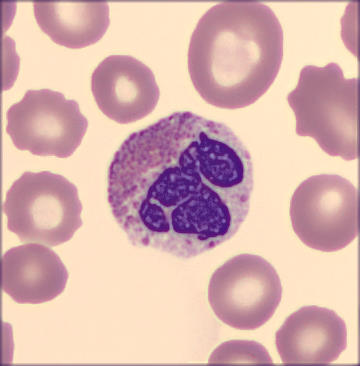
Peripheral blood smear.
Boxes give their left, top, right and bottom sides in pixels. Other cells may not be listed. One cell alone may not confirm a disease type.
left=104, top=109, right=253, bottom=260: eosinophil